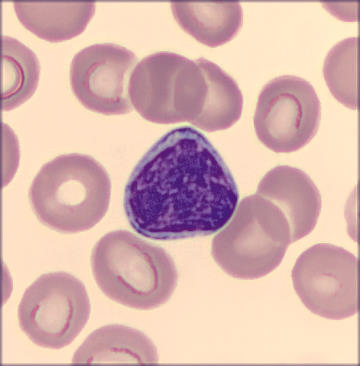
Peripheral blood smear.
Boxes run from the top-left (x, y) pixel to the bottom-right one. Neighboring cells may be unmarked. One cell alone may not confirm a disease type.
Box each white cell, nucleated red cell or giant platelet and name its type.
Chronic lymphocytic leukemia cell: (122, 125) to (239, 241)